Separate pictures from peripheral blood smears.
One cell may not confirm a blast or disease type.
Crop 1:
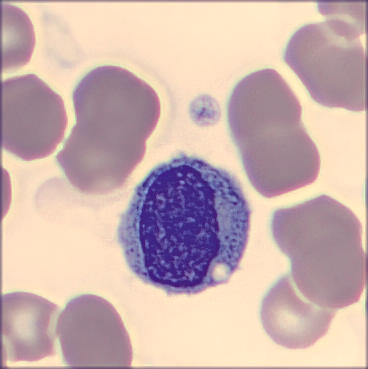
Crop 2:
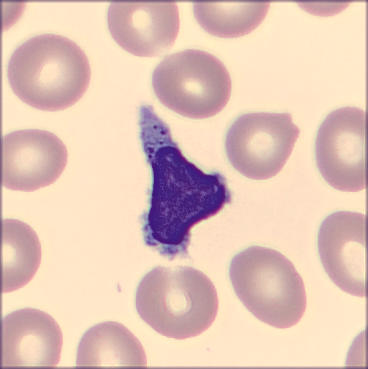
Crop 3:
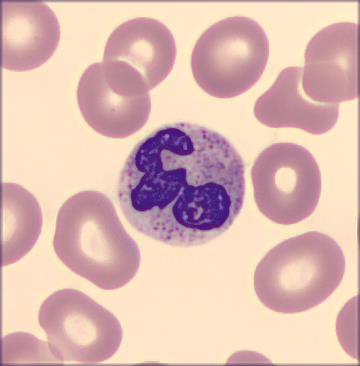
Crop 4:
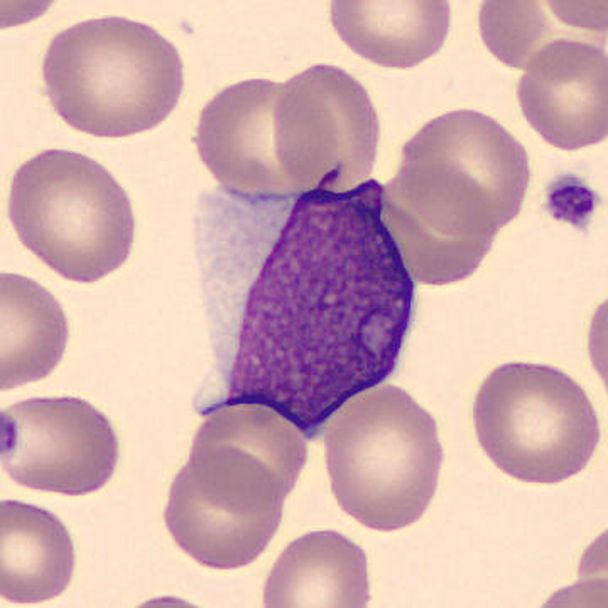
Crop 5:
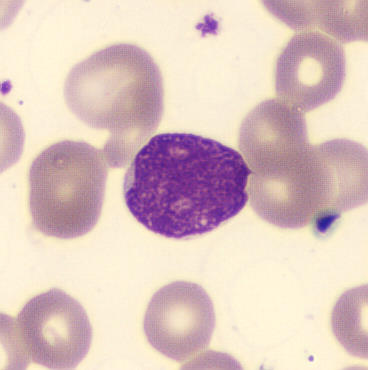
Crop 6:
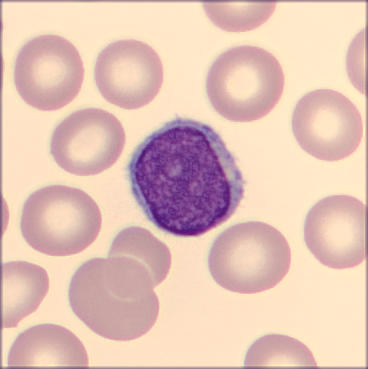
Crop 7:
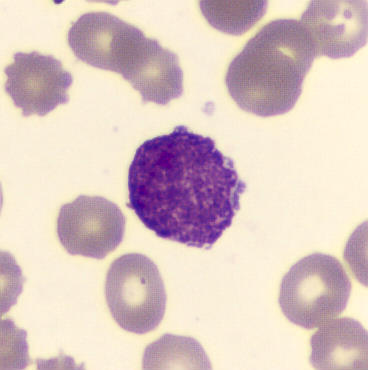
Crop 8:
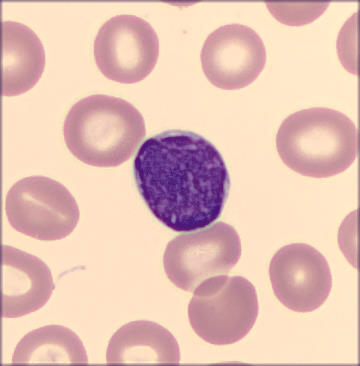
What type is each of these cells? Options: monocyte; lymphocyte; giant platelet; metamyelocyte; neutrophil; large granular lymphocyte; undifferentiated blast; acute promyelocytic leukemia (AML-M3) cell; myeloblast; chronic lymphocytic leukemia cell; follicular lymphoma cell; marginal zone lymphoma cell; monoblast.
Crop 1: monocyte
Crop 2: large granular lymphocyte
Crop 3: neutrophil
Crop 4: myeloblast
Crop 5: myeloblast or undifferentiated blast (labeled differently on repeated readings)
Crop 6: marginal zone lymphoma cell
Crop 7: acute promyelocytic leukemia (AML-M3) cell
Crop 8: chronic lymphocytic leukemia cell